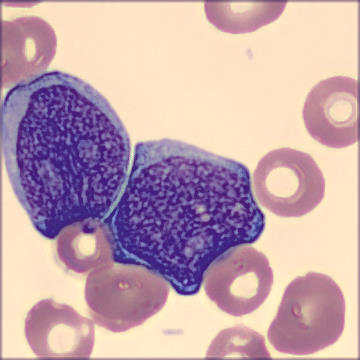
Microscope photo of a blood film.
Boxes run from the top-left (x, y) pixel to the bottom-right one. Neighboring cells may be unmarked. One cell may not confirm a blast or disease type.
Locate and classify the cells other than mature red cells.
Undifferentiated blast: (1, 67) to (131, 240)
Undifferentiated blast: (102, 136) to (266, 295)